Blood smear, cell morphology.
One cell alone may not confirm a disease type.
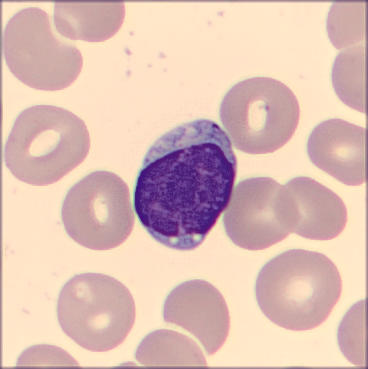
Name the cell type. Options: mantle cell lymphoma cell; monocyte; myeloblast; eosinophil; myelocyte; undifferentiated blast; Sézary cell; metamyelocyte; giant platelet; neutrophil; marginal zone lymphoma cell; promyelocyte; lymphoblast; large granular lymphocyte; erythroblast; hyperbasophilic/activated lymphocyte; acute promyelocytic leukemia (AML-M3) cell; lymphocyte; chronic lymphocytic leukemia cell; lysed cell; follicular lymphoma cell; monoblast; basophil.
The cell is a chronic lymphocytic leukemia cell.